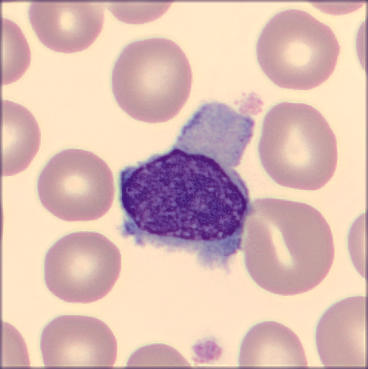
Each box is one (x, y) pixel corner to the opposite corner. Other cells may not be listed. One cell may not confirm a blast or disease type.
Peripheral blood smear.
(117, 102) to (256, 268): marginal zone lymphoma cell